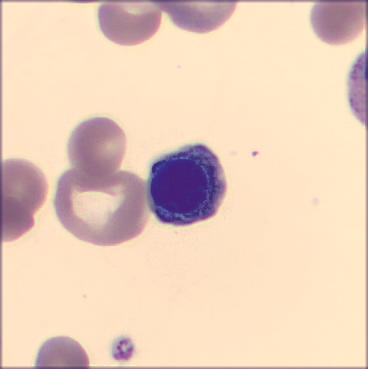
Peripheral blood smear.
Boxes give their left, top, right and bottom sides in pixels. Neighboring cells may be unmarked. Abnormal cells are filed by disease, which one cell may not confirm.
Erythroblast: left=145, top=141, right=225, bottom=226